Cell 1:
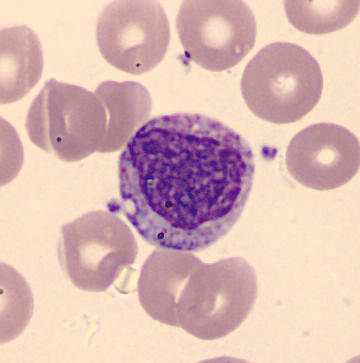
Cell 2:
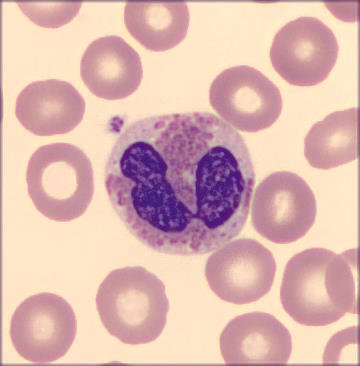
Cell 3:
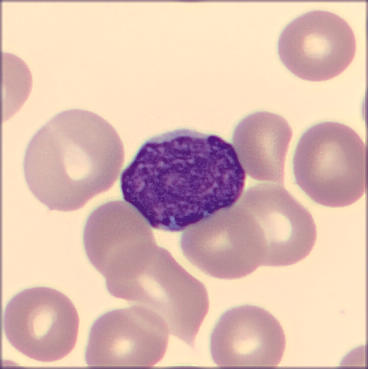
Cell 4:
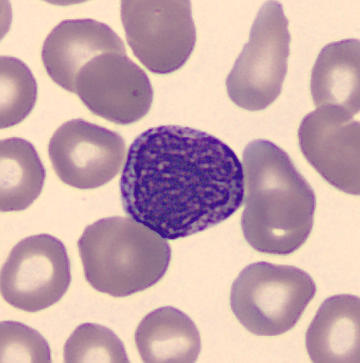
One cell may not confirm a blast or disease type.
Separate pictures from peripheral blood smears.
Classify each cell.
Cell 1: myelocyte
Cell 2: eosinophil
Cell 3: lymphoblast
Cell 4: myelocyte